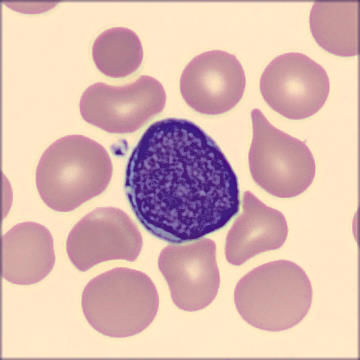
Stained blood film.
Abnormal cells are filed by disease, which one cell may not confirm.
The cell is an undifferentiated blast.